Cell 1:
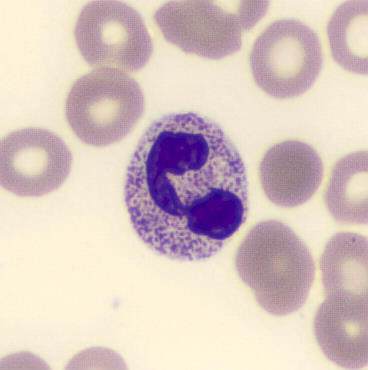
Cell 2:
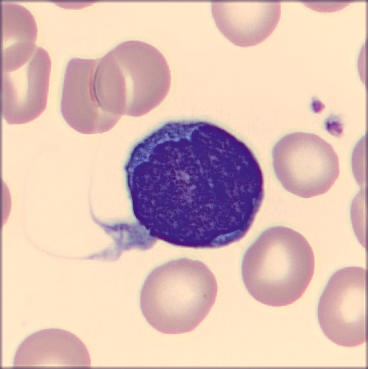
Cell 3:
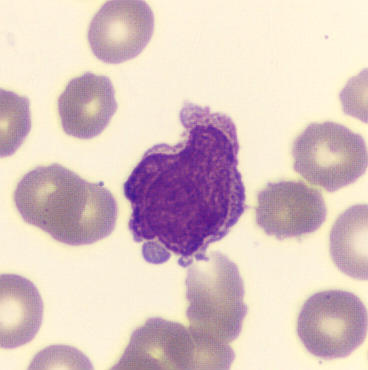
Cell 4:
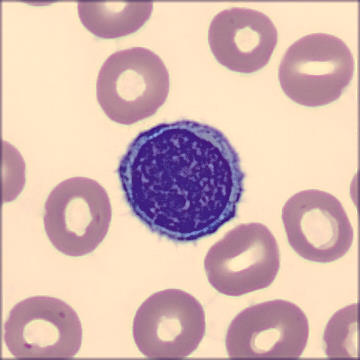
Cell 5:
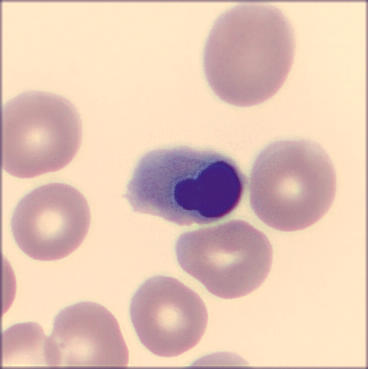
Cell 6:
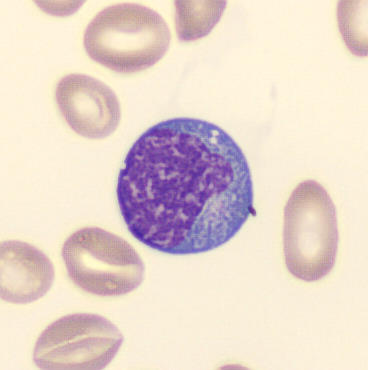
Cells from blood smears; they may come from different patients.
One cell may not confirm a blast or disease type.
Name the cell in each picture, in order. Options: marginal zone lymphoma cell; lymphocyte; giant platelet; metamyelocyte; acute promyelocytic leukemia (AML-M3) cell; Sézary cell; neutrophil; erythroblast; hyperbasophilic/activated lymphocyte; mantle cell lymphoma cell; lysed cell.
Cell 1: neutrophil
Cell 2: Sézary cell
Cell 3: acute promyelocytic leukemia (AML-M3) cell
Cell 4: mantle cell lymphoma cell
Cell 5: erythroblast
Cell 6: hyperbasophilic/activated lymphocyte